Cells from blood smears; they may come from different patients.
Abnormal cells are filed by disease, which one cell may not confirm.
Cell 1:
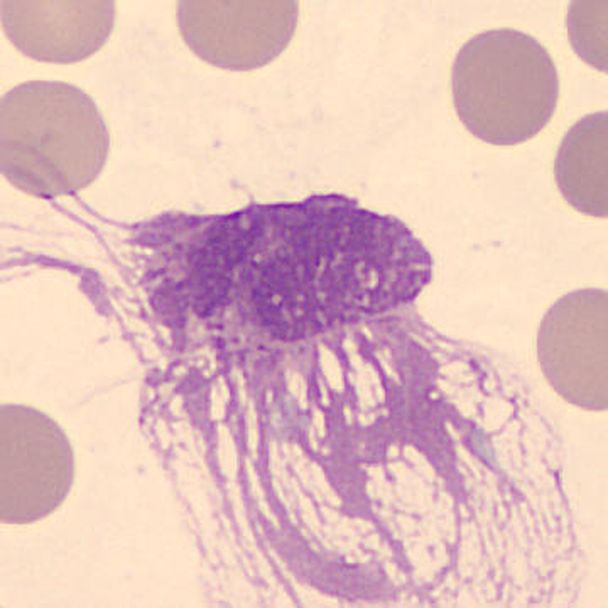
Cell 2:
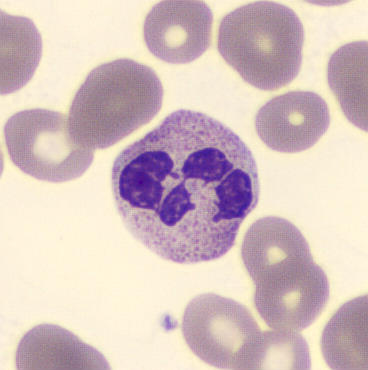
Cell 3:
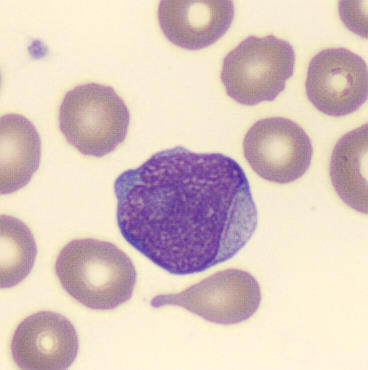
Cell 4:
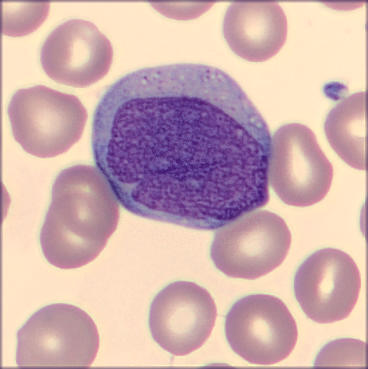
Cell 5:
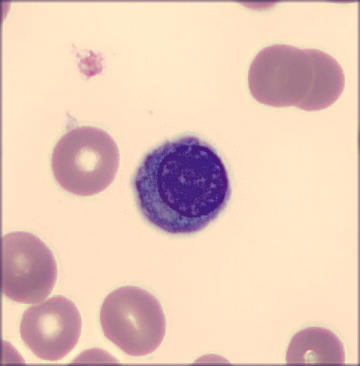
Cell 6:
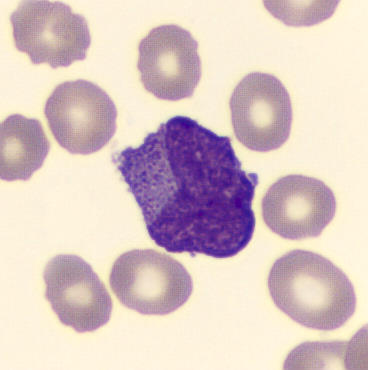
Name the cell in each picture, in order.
Cell 1: lysed cell
Cell 2: neutrophil
Cell 3: undifferentiated blast
Cell 4: monoblast
Cell 5: erythroblast
Cell 6: acute promyelocytic leukemia (AML-M3) cell